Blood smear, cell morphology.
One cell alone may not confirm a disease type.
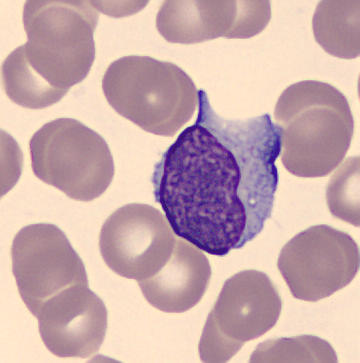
Cell type: hyperbasophilic/activated lymphocyte.